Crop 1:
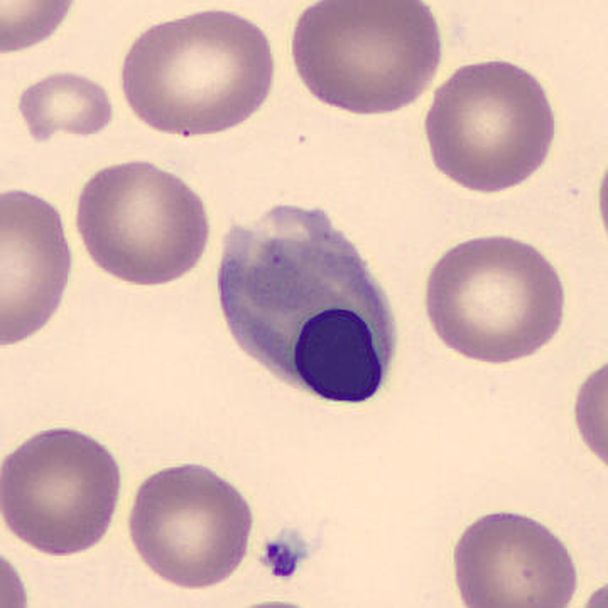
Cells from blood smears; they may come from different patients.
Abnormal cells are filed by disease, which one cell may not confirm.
Erythroblast.
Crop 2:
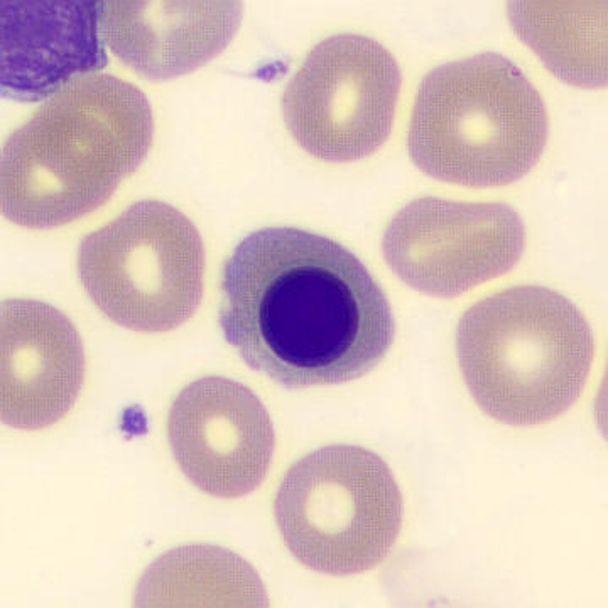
Erythroblast.
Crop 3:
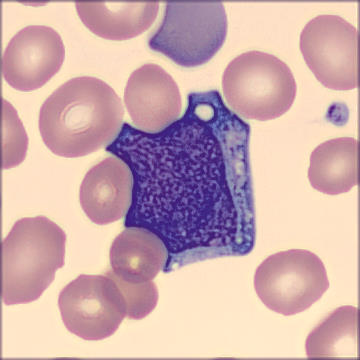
Lymphoblast.